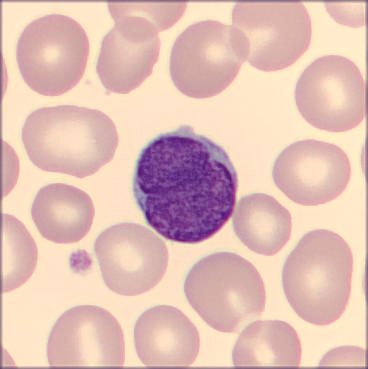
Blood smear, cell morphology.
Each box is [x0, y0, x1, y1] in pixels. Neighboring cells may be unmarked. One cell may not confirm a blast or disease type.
Sézary cell: [131, 124, 238, 244]